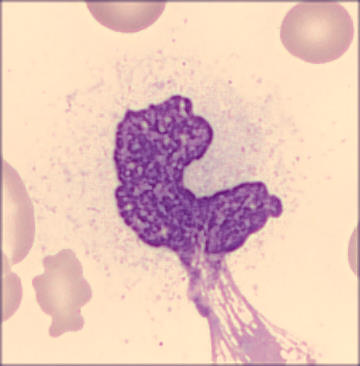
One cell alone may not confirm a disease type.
Blood smear, cell morphology.
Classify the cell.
This is a lysed cell.